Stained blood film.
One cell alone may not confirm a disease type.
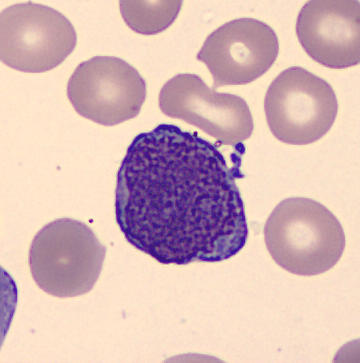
This is a myeloblast.